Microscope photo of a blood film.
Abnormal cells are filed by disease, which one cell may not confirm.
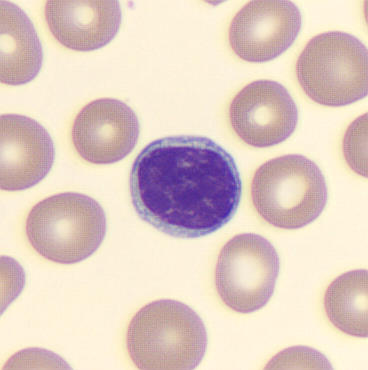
The cell is a chronic lymphocytic leukemia cell.